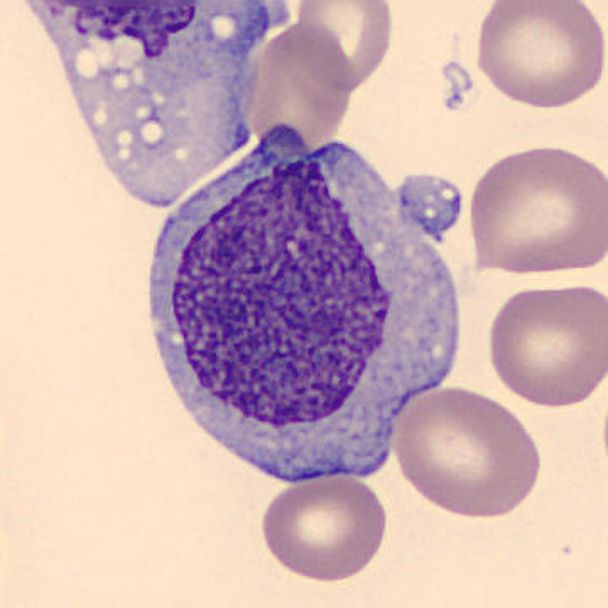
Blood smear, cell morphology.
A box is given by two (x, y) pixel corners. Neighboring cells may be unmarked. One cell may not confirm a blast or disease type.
(145, 124)-(451, 489): monoblast